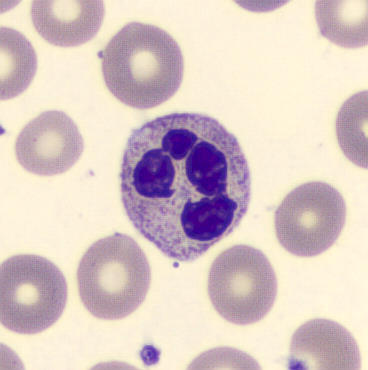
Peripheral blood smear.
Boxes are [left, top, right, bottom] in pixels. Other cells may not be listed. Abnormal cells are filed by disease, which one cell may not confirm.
Neutrophil: [117, 110, 254, 262]